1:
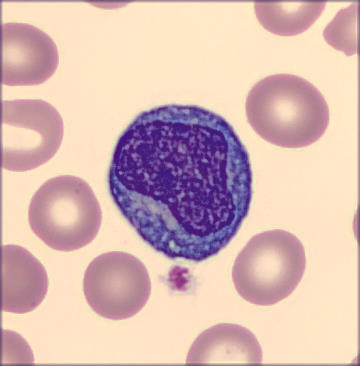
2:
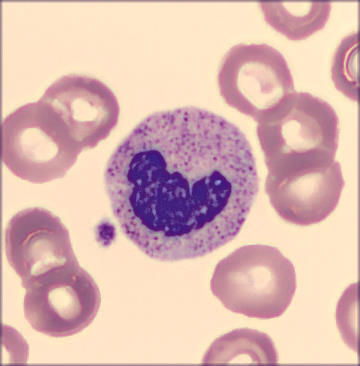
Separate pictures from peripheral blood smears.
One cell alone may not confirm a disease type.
1: hyperbasophilic/activated lymphocyte
2: neutrophil